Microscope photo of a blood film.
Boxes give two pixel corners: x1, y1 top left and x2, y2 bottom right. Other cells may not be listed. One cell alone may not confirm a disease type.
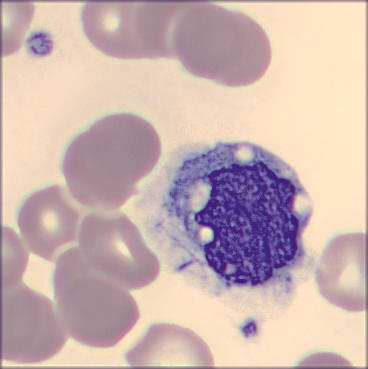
x1=148 y1=136 x2=315 y2=313: monocyte